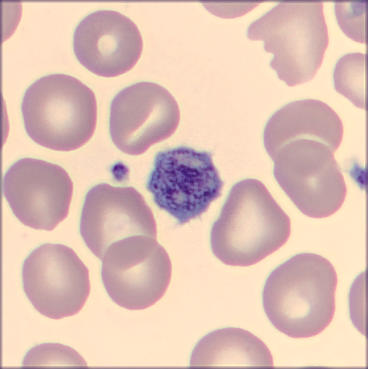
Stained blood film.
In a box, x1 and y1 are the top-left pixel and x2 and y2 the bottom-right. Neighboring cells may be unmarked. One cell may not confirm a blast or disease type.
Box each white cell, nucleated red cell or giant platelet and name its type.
Giant platelet: x1=147 y1=144 x2=223 y2=222